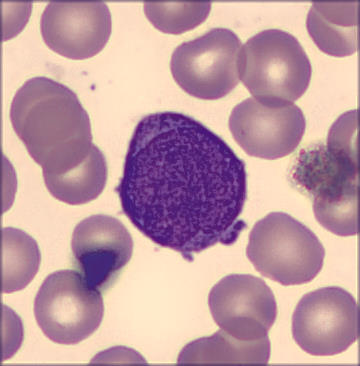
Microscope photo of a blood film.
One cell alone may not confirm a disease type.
Classified as an acute promyelocytic leukemia (AML-M3) cell.